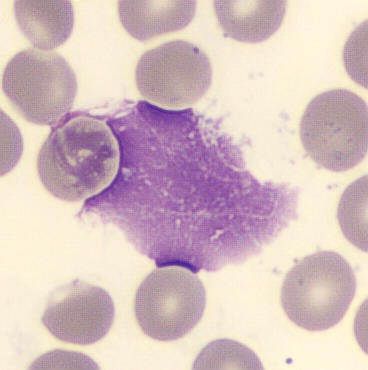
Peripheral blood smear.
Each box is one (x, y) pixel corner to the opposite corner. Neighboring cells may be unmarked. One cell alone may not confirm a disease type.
Lysed cell: (40, 96) to (299, 276)